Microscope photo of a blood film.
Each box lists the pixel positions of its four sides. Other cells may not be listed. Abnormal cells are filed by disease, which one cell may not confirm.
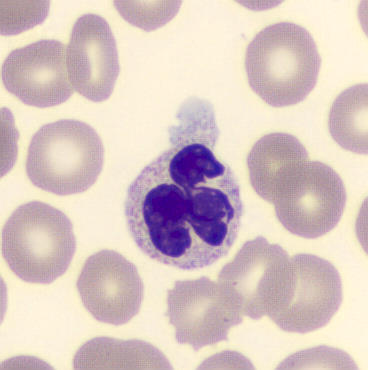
left=123, top=142, right=245, bottom=272: neutrophil